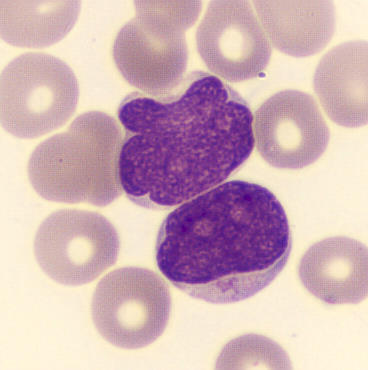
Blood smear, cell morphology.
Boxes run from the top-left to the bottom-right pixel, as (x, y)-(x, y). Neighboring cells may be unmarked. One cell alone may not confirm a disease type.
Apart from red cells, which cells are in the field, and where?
Myeloblast: (117, 69)-(256, 213)
Myeloblast: (154, 178)-(296, 306)